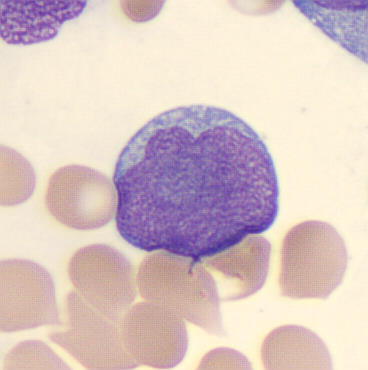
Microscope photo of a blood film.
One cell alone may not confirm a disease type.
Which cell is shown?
Myeloblast.